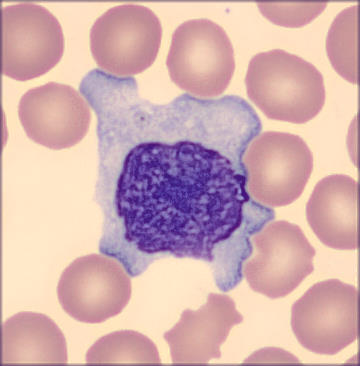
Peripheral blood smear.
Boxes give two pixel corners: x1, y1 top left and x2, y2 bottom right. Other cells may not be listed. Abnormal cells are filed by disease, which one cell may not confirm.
Marginal zone lymphoma cell: x1=93 y1=92 x2=271 y2=288